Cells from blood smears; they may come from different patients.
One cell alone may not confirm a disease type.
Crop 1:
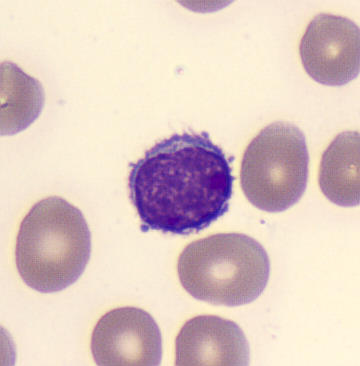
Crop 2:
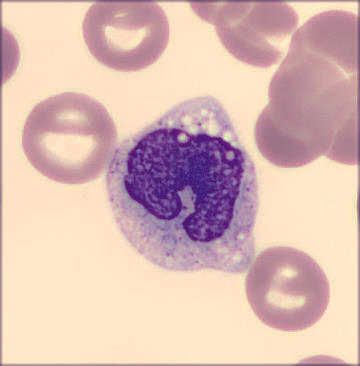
Crop 1: lymphocyte
Crop 2: monocyte